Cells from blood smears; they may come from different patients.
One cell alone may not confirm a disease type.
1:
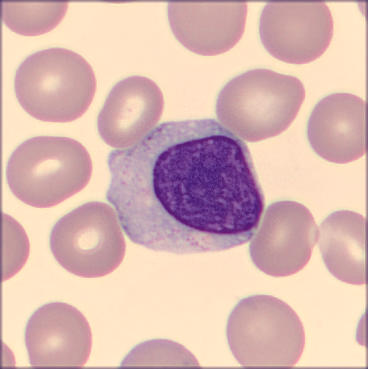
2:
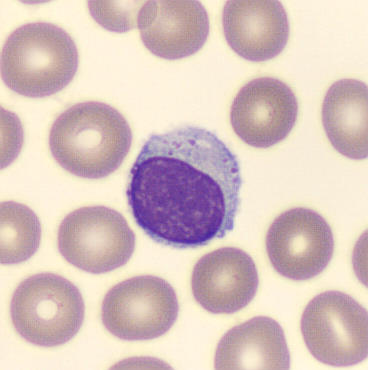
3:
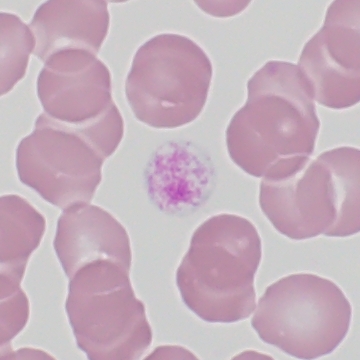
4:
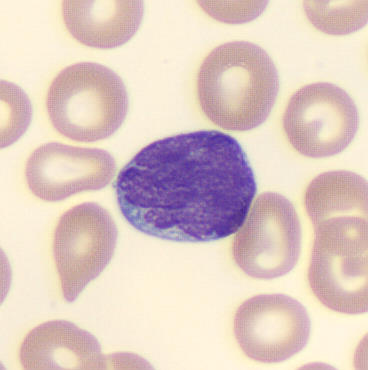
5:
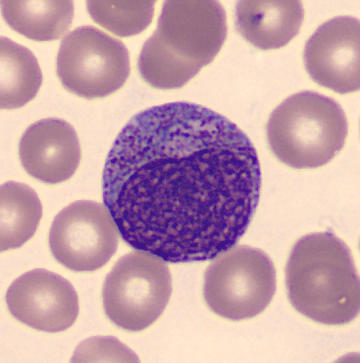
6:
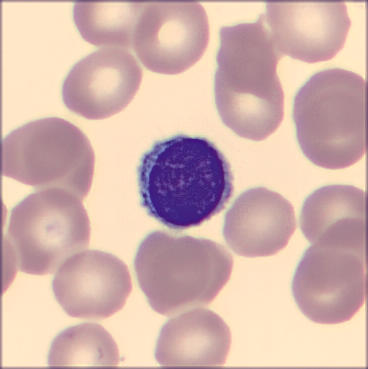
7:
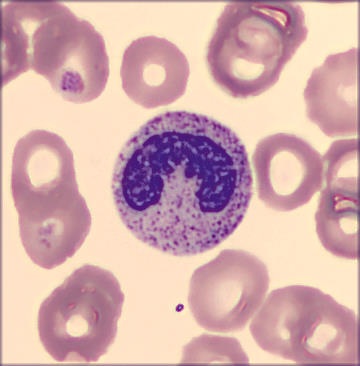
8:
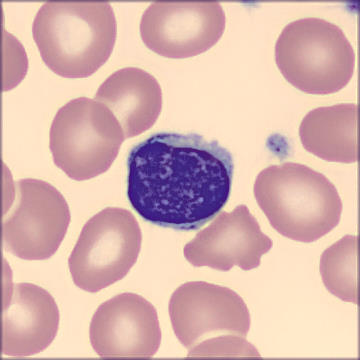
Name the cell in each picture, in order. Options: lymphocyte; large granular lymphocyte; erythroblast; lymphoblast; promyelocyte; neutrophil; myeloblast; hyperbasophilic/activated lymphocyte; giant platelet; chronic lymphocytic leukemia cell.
1: lymphocyte
2: large granular lymphocyte
3: giant platelet
4: lymphoblast
5: promyelocyte
6: lymphocyte
7: neutrophil
8: chronic lymphocytic leukemia cell